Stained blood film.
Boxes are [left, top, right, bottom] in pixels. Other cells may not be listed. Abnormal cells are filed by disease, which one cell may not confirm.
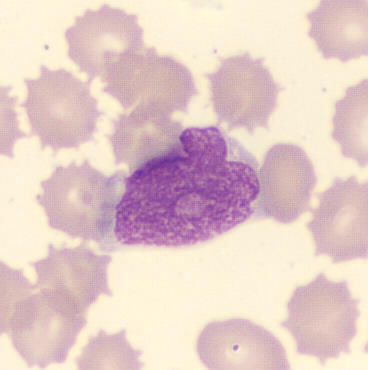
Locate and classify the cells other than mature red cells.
Undifferentiated blast: [114, 123, 263, 251]